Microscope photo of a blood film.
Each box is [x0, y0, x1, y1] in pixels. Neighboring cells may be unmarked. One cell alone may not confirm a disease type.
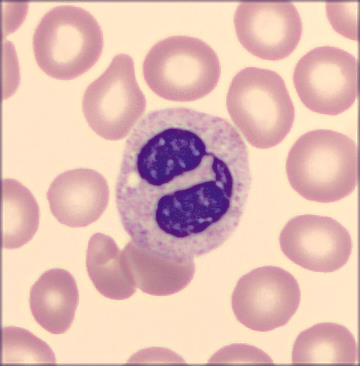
[113, 105, 253, 259]: neutrophil